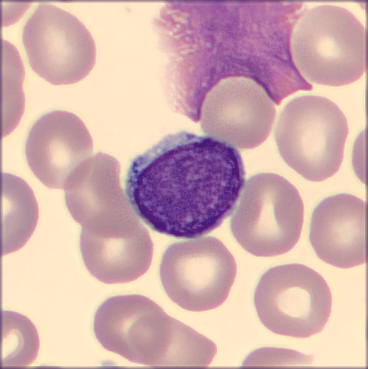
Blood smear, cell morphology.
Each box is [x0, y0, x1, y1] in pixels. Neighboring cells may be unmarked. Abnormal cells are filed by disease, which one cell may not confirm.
Chronic lymphocytic leukemia cell: [124, 129, 246, 237]
Lysed cell: [144, 0, 316, 118]